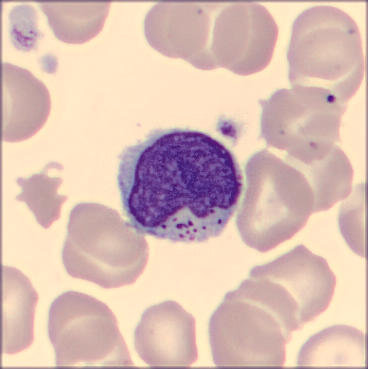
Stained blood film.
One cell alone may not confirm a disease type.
Large granular lymphocyte.